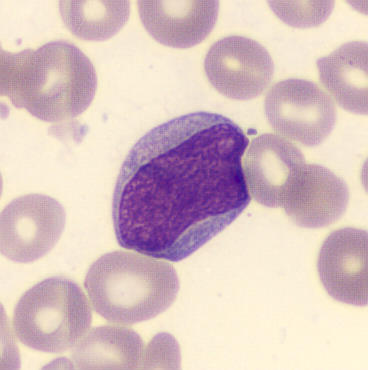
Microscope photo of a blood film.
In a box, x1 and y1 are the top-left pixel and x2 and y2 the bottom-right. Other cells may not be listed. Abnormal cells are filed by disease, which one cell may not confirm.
Myeloblast: x1=108 y1=110 x2=252 y2=264